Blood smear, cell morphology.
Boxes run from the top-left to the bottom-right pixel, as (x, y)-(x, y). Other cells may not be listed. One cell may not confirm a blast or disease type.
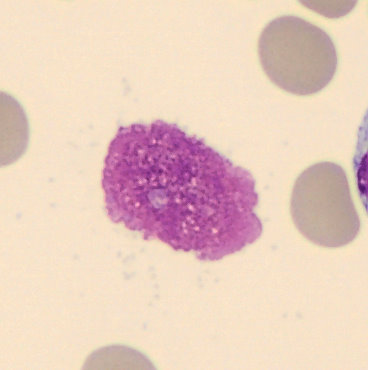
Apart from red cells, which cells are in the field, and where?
Lysed cell: (97, 117)-(262, 262)